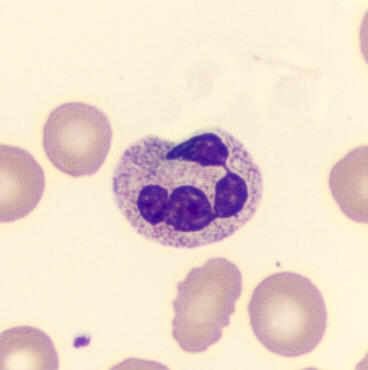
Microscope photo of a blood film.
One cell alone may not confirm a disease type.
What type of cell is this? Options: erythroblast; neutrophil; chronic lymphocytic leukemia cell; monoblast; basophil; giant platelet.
This is a neutrophil.